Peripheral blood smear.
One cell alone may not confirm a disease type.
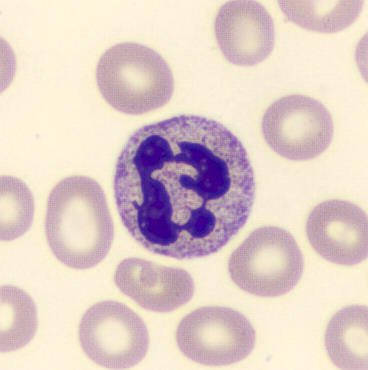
Neutrophil.